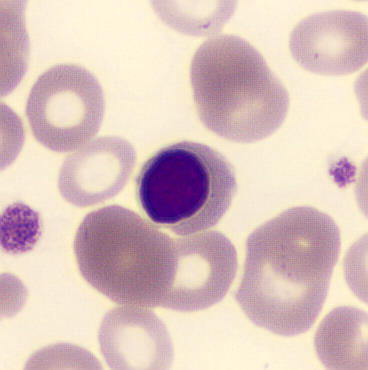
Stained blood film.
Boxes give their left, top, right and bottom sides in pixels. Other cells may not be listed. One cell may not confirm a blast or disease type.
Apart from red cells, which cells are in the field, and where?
Erythroblast: left=137, top=137, right=237, bottom=234